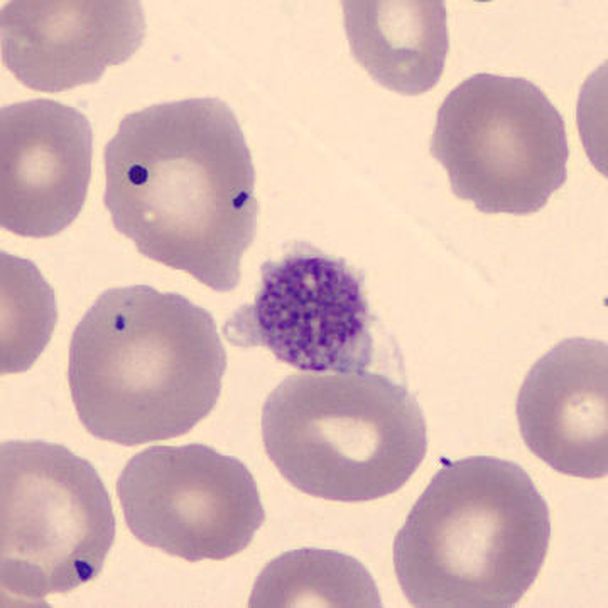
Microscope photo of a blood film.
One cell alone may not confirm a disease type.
Classified as a giant platelet.